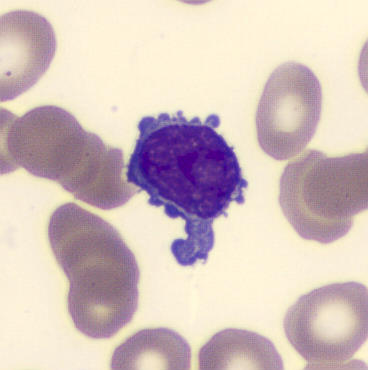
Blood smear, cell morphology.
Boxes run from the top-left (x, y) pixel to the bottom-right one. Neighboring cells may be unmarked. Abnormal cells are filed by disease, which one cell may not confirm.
Hyperbasophilic/activated lymphocyte: (127, 109) to (250, 227)